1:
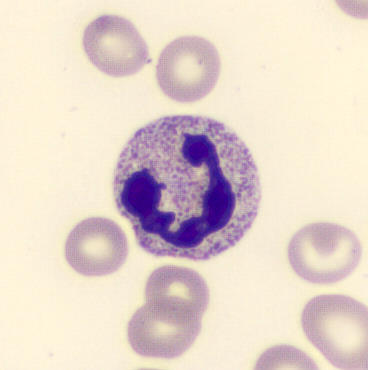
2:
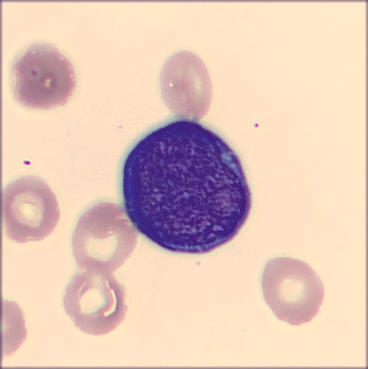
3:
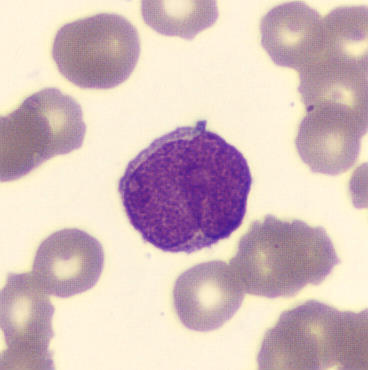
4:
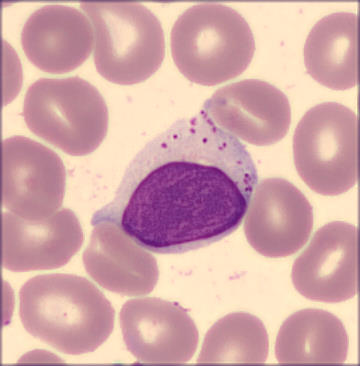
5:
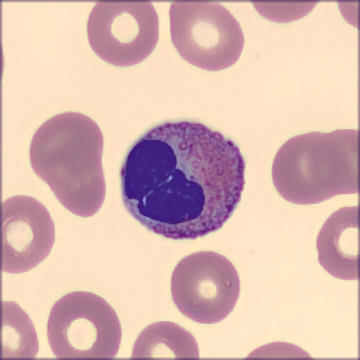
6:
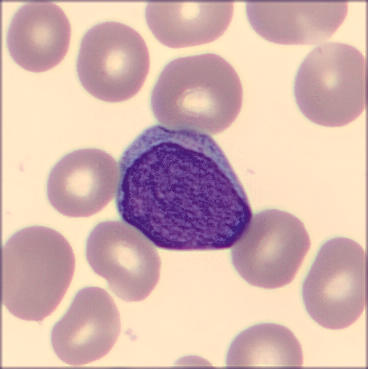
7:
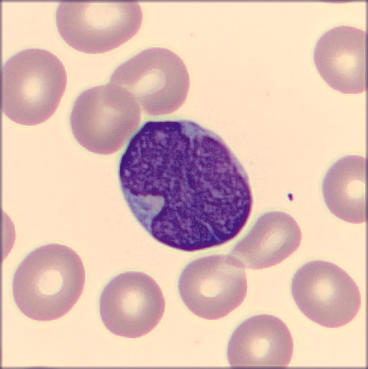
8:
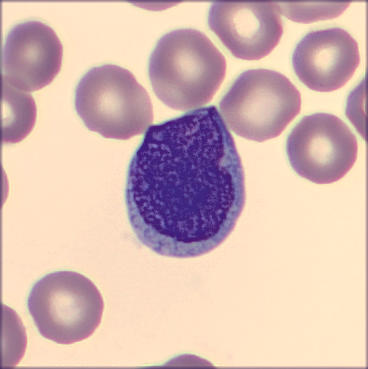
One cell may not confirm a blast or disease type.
Cells from blood smears; they may come from different patients.
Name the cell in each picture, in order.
1: neutrophil
2: lymphoblast
3: acute promyelocytic leukemia (AML-M3) cell
4: large granular lymphocyte
5: eosinophil
6: myeloblast
7: lymphoblast
8: lymphoblast